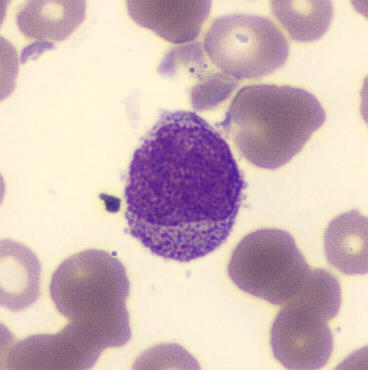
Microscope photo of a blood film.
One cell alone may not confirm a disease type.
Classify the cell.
This is a myeloblast.